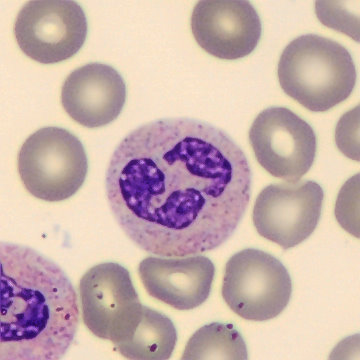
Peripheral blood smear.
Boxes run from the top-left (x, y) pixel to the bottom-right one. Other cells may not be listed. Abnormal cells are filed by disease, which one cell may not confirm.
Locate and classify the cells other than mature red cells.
Neutrophil: (0, 239) to (80, 360)
Neutrophil: (102, 115) to (253, 258)